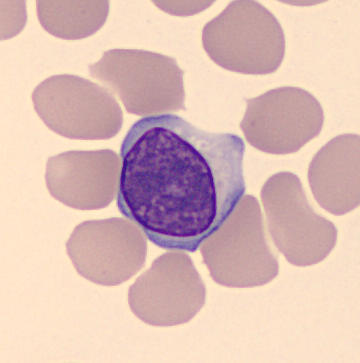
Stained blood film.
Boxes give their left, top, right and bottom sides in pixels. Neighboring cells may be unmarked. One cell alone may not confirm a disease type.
left=115, top=112, right=231, bottom=254: hyperbasophilic/activated lymphocyte